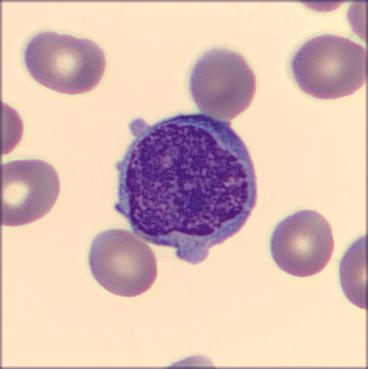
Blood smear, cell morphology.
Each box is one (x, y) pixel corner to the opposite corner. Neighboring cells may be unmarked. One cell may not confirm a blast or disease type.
Lymphoblast: (115, 111) to (259, 265)